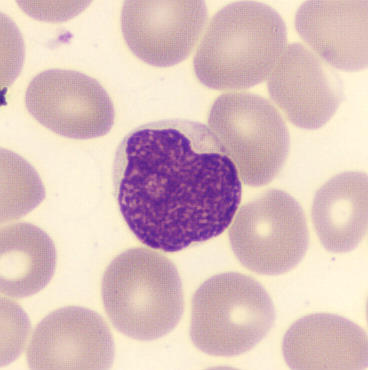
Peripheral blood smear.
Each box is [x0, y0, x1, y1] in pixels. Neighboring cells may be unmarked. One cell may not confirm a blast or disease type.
Myeloblast: [111, 117, 243, 253]